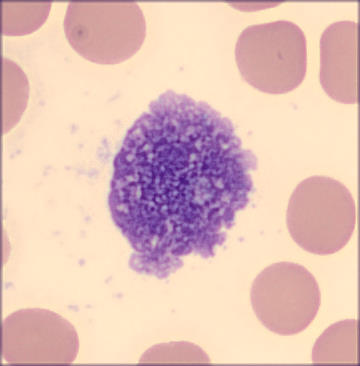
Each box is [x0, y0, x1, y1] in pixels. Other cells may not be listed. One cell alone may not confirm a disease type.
Blood smear, cell morphology.
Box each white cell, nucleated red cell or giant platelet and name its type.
Lysed cell: [104, 92, 255, 279]